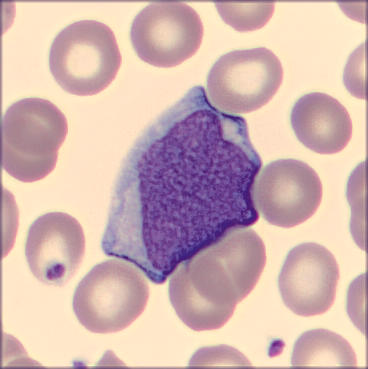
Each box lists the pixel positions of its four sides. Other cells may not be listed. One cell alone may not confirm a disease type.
Peripheral blood smear.
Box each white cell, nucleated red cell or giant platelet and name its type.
Myeloblast: left=98, top=84, right=262, bottom=287